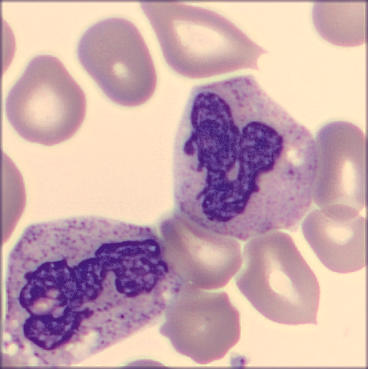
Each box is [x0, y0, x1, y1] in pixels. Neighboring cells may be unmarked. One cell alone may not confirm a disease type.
Microscope photo of a blood film.
[4, 211, 173, 366]: neutrophil
[170, 76, 316, 241]: neutrophil